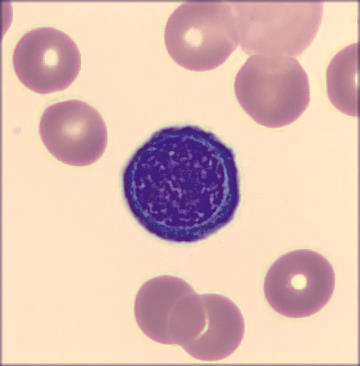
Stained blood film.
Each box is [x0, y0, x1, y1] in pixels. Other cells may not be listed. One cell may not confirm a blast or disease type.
[120, 122, 242, 246]: erythroblast